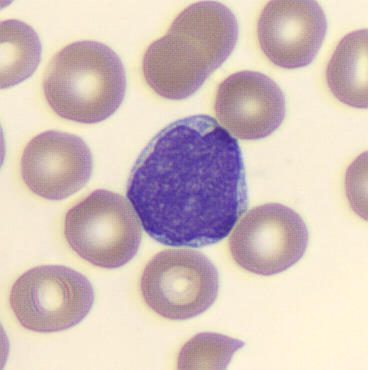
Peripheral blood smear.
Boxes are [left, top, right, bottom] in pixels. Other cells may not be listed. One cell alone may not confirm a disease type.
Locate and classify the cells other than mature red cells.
Myeloblast: [124, 110, 251, 249]